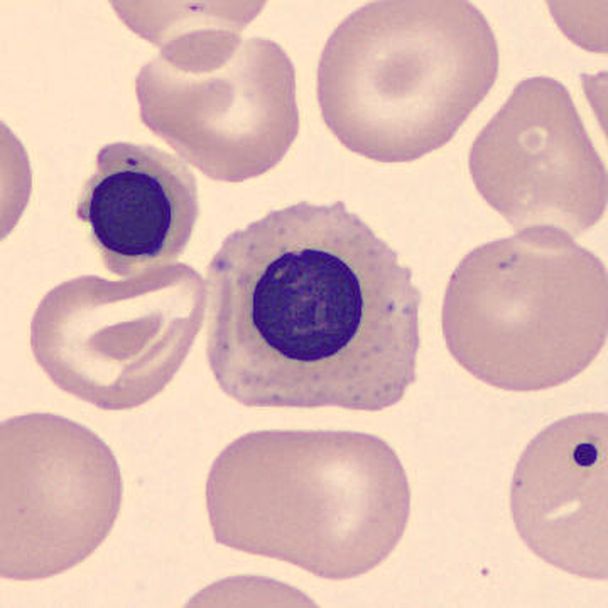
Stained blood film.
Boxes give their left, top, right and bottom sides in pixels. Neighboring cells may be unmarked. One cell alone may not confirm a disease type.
Erythroblast: left=80, top=140, right=201, bottom=277
Erythroblast: left=205, top=198, right=423, bottom=418